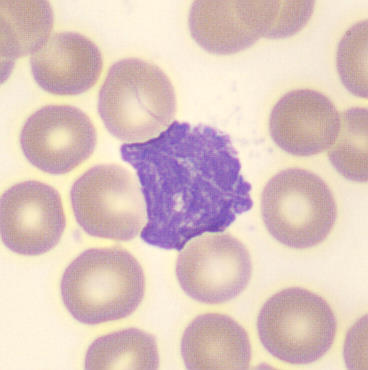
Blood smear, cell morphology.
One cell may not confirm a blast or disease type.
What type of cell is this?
This is a lysed cell.